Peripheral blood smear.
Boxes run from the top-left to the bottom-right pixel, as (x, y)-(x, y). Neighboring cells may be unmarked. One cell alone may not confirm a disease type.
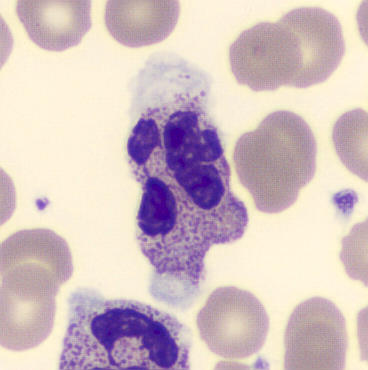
(125, 48)-(246, 315): neutrophil